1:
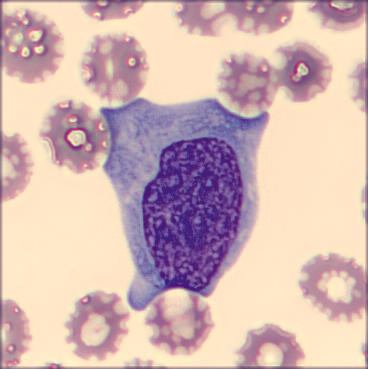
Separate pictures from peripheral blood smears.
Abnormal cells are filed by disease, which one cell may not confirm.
Hyperbasophilic/activated lymphocyte.
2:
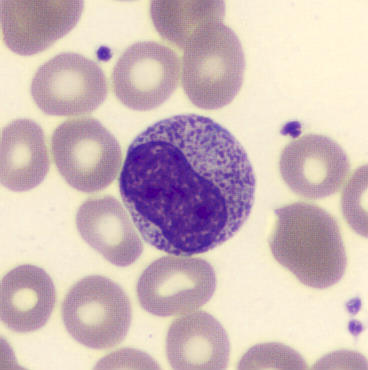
Metamyelocyte.
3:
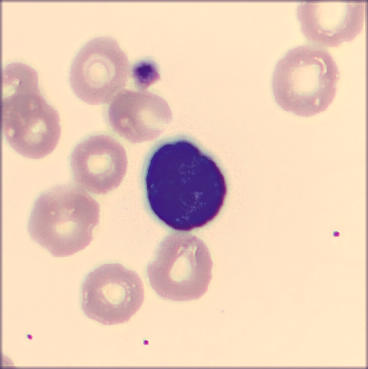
Lymphoblast.